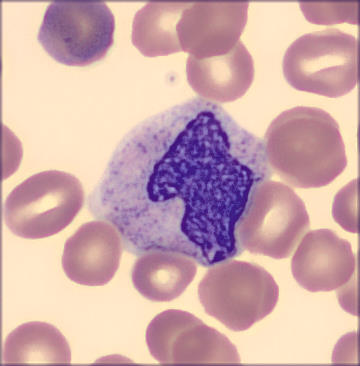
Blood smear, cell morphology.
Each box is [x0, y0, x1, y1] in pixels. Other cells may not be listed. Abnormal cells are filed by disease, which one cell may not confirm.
[89, 98, 268, 271]: metamyelocyte